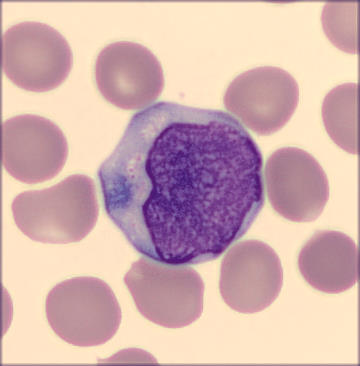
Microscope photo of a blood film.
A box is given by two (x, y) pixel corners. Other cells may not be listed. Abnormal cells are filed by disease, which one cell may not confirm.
(97, 101)-(265, 266): hyperbasophilic/activated lymphocyte